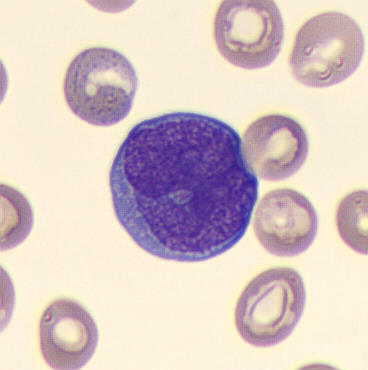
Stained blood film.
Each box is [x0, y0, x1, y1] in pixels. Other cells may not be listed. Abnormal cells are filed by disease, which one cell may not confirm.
[104, 108, 260, 267]: acute promyelocytic leukemia (AML-M3) cell